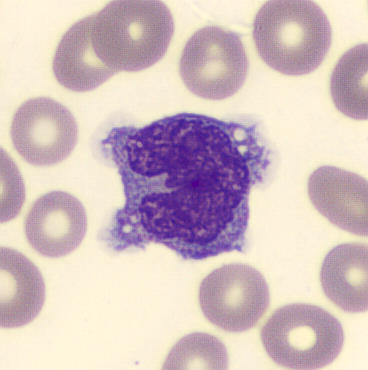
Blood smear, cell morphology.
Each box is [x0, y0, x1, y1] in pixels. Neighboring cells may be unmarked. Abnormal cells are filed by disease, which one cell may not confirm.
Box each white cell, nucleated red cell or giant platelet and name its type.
Monocyte: [93, 109, 270, 262]